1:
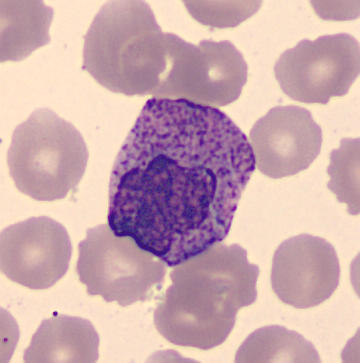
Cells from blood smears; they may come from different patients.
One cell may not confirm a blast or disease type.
Metamyelocyte.
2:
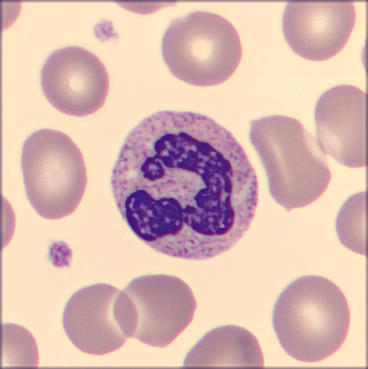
Neutrophil.
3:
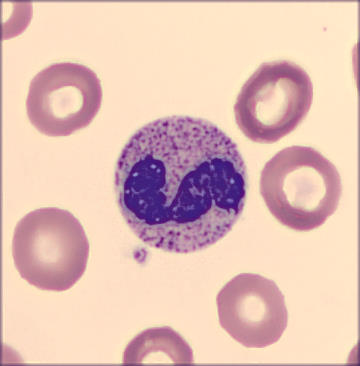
Neutrophil.
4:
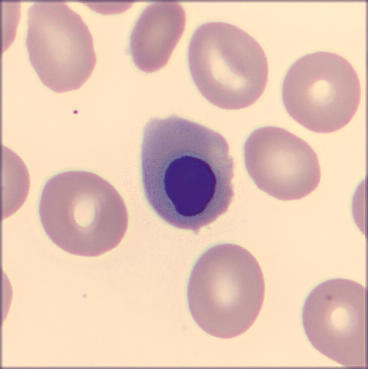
Erythroblast.